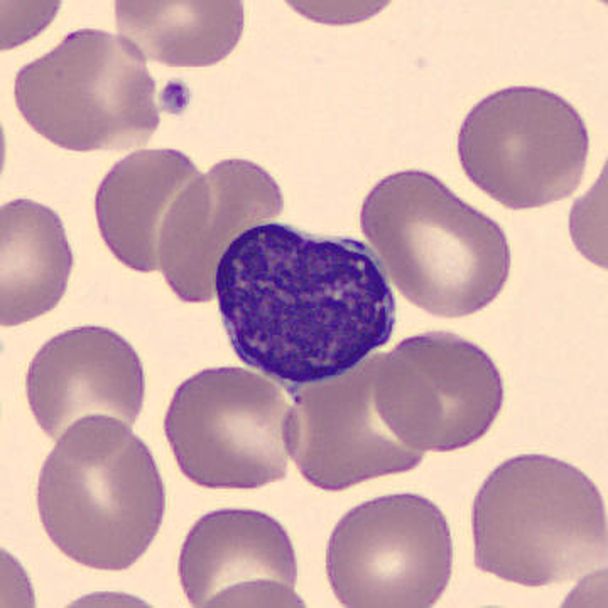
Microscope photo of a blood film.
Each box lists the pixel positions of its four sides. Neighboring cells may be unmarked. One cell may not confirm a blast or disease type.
Chronic lymphocytic leukemia cell: left=213, top=221, right=397, bottom=383